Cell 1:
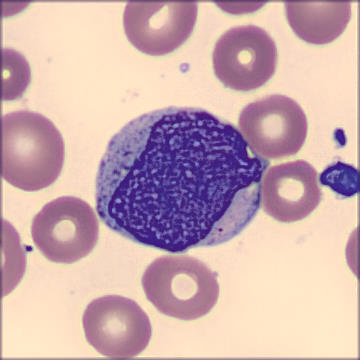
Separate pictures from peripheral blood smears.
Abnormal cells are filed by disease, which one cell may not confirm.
Acute promyelocytic leukemia (AML-M3) cell.
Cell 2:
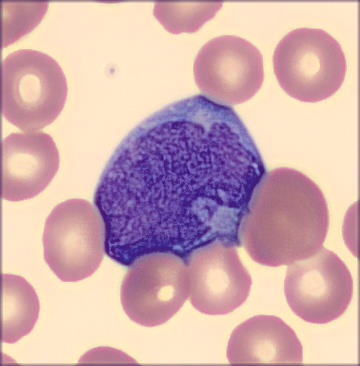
Lymphocyte.
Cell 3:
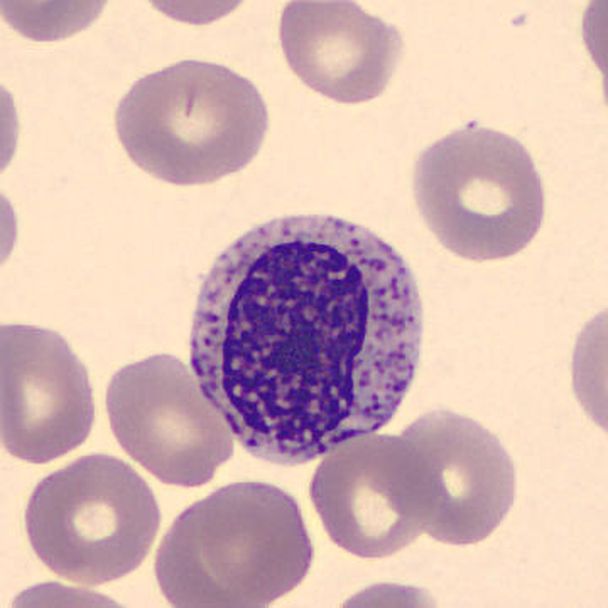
Myelocyte.
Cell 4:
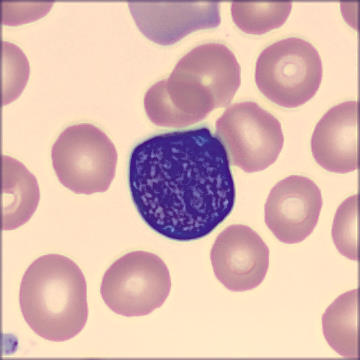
Lymphoblast.
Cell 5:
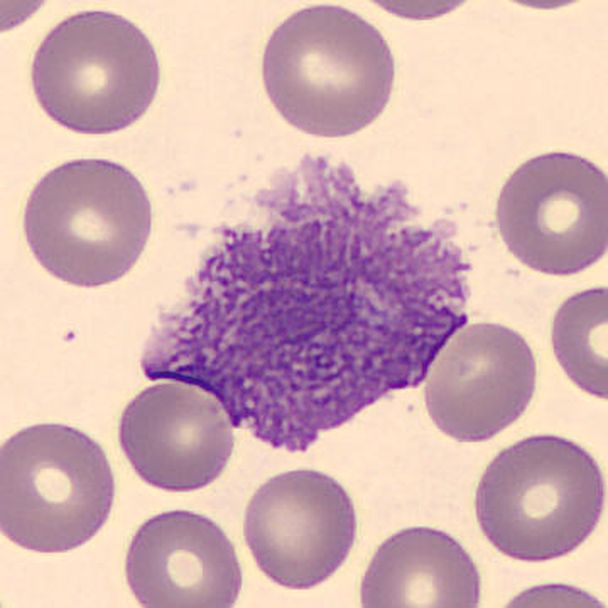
Lysed cell.
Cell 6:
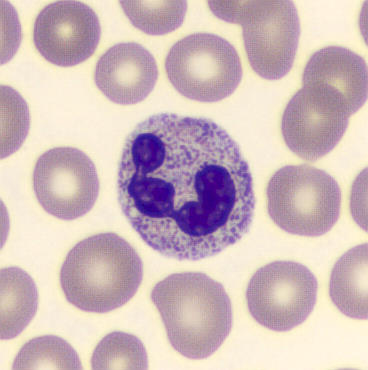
Neutrophil.